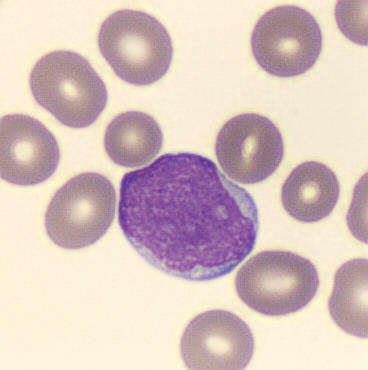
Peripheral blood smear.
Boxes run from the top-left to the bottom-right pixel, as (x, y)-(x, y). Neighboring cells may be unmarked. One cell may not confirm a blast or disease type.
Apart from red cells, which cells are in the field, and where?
Undifferentiated blast: (115, 148)-(260, 284)